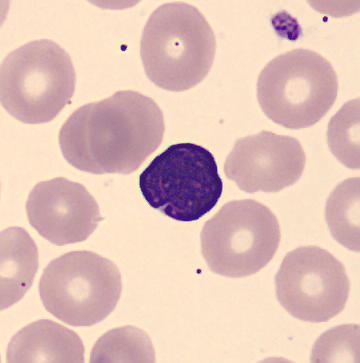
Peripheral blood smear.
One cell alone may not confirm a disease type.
Classified as a follicular lymphoma cell.